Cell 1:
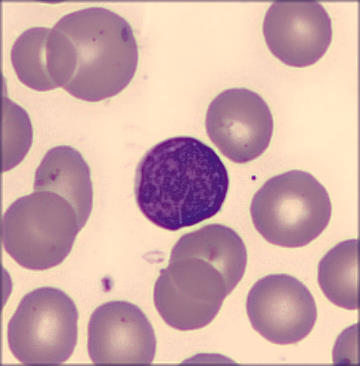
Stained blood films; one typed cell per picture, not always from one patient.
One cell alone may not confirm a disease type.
Follicular lymphoma cell.
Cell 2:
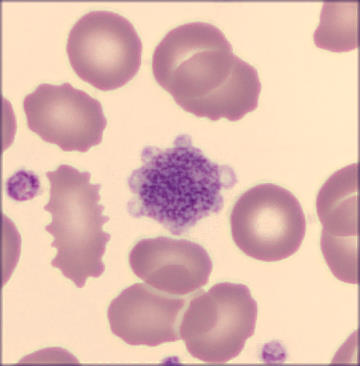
Giant platelet.